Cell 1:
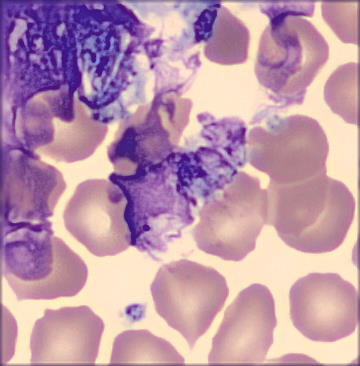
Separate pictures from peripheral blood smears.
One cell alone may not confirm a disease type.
Lysed cell.
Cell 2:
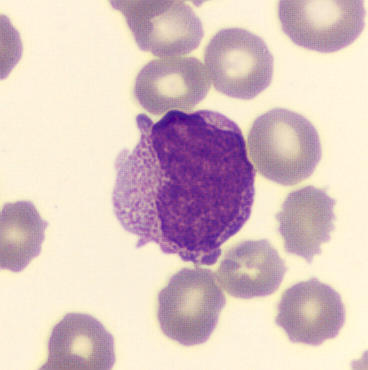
Acute promyelocytic leukemia (AML-M3) cell.
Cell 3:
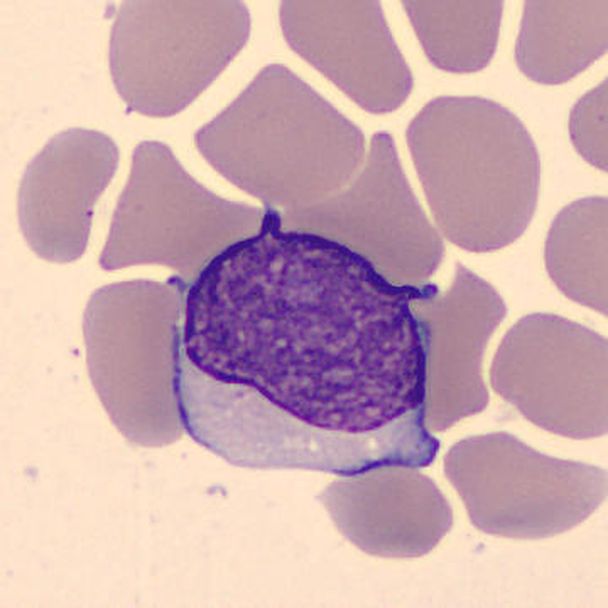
Lymphocyte.
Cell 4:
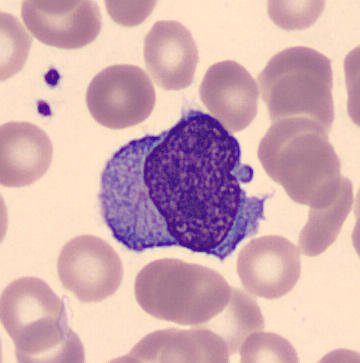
Hyperbasophilic/activated lymphocyte.
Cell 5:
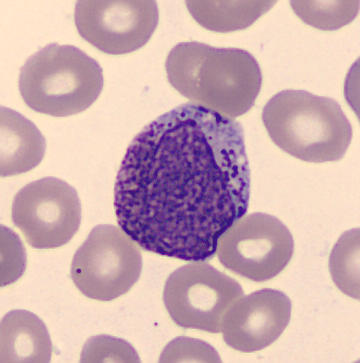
Basophil.
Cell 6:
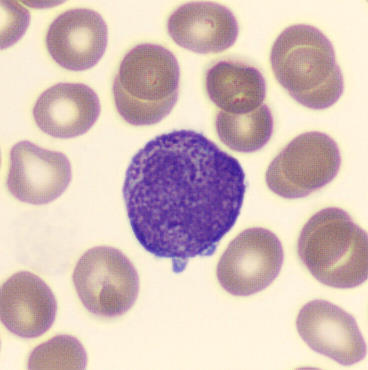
Acute promyelocytic leukemia (AML-M3) cell.